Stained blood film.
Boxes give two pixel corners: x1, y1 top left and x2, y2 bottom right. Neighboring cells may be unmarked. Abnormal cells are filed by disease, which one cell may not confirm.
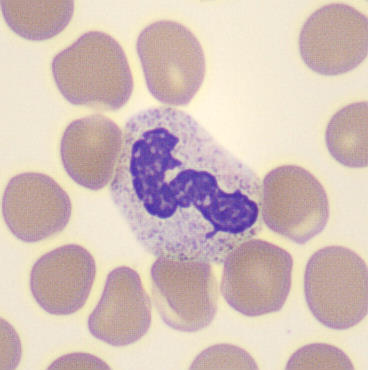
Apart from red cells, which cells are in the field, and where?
Neutrophil: x1=107 y1=105 x2=263 y2=267